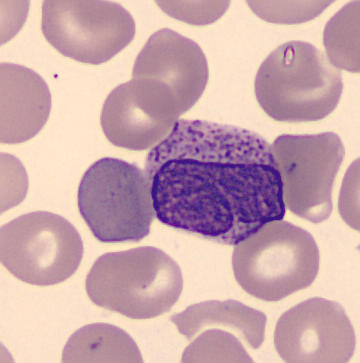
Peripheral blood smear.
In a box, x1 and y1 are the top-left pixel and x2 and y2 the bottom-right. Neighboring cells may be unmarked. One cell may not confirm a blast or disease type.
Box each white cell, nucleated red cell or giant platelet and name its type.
Metamyelocyte: x1=144 y1=116 x2=283 y2=247